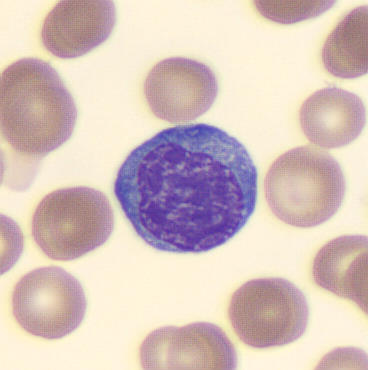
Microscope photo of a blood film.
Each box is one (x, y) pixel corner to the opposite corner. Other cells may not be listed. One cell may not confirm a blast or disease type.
Hyperbasophilic/activated lymphocyte: (110, 119) to (263, 259)